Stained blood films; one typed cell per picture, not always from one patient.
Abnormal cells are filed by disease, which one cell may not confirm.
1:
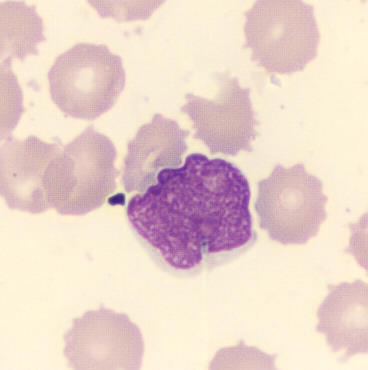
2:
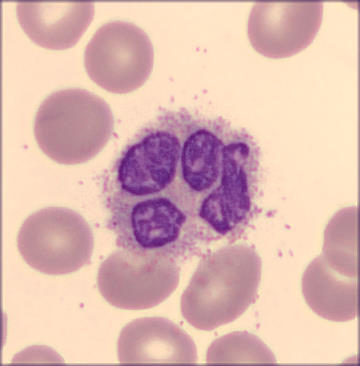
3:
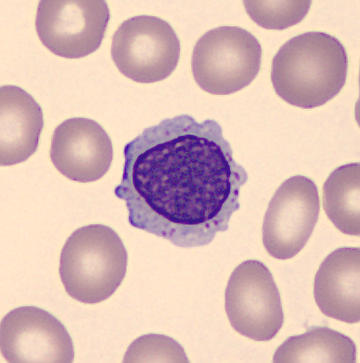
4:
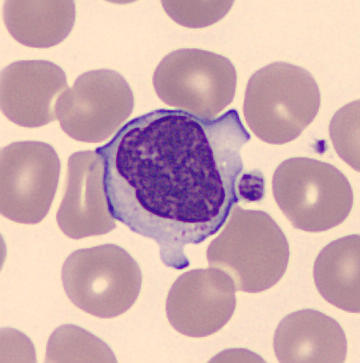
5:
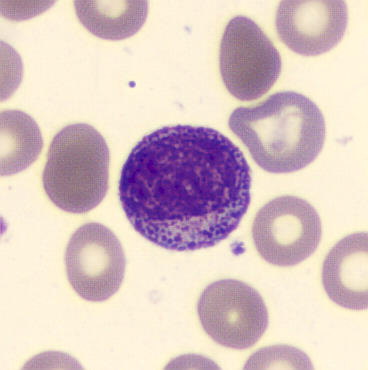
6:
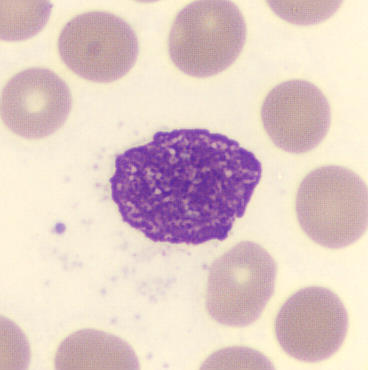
1: undifferentiated blast
2: lysed cell
3: large granular lymphocyte
4: large granular lymphocyte
5: myelocyte
6: lysed cell